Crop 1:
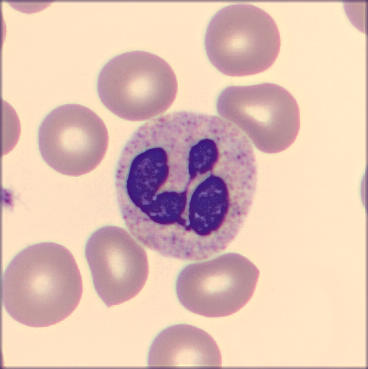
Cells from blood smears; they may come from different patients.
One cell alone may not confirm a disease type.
Neutrophil.
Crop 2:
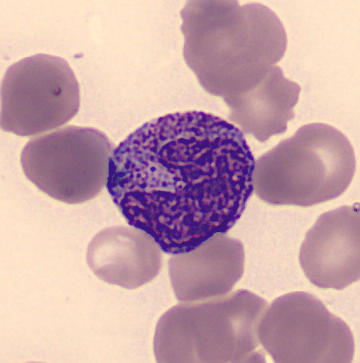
Metamyelocyte.
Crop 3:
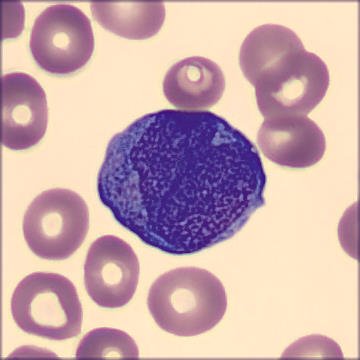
Acute promyelocytic leukemia (AML-M3) cell.
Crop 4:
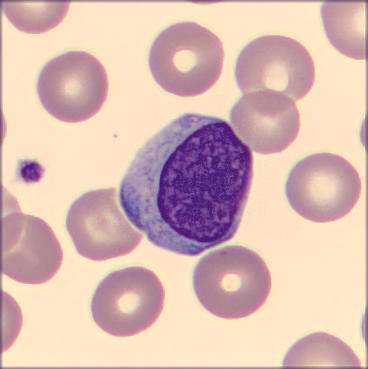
Hyperbasophilic/activated lymphocyte.